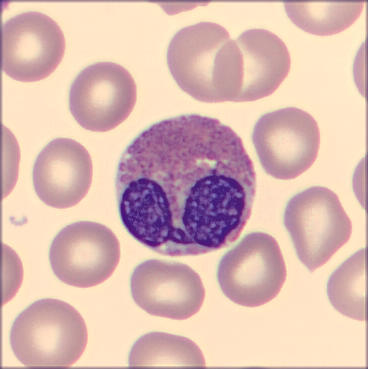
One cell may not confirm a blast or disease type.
Stained blood film.
The cell is an eosinophil.